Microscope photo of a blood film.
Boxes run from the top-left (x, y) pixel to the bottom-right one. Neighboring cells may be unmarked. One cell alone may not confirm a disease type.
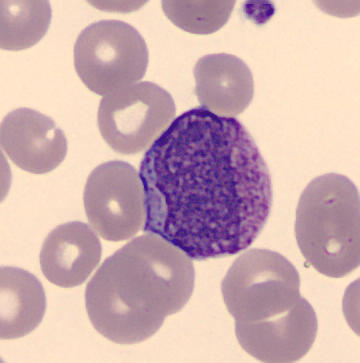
Myelocyte: (137, 105) to (274, 261)